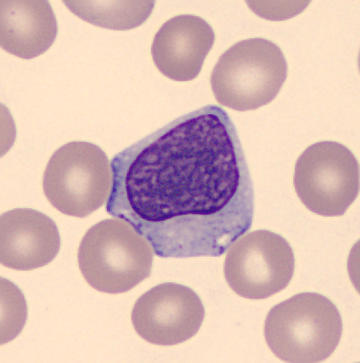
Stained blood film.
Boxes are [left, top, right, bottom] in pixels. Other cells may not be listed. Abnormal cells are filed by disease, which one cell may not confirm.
[107, 103, 255, 257]: hyperbasophilic/activated lymphocyte